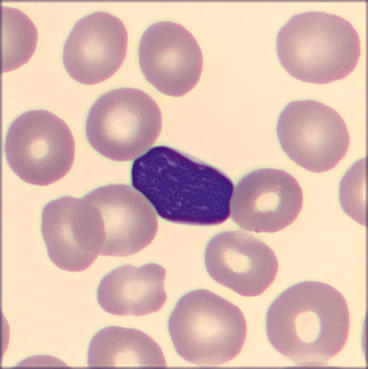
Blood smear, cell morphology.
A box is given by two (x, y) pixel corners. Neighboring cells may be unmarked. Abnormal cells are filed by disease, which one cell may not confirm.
(128, 144)-(235, 225): follicular lymphoma cell